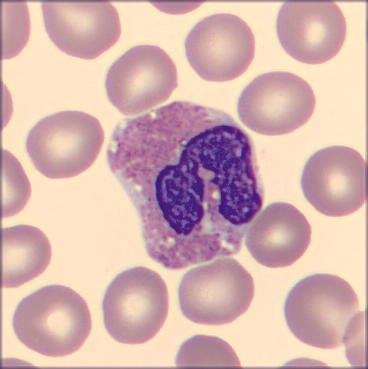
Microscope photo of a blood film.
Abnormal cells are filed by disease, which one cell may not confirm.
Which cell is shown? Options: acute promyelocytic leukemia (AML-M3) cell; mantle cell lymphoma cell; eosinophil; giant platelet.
Eosinophil.